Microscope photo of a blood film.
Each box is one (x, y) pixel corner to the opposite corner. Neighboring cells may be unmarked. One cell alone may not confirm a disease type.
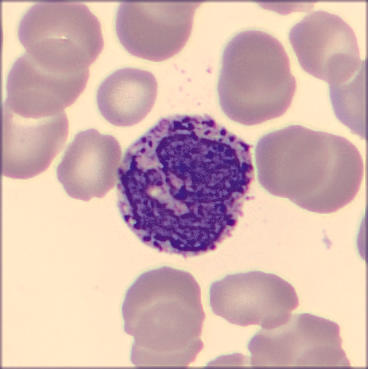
Basophil: (115, 112) to (255, 260)